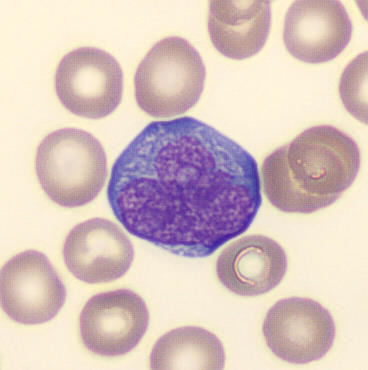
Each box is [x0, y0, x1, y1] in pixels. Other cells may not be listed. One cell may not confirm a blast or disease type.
Microscope photo of a blood film.
[105, 107, 265, 259]: hyperbasophilic/activated lymphocyte